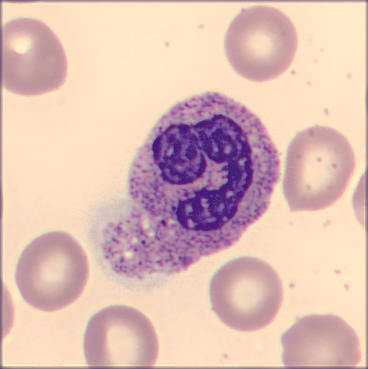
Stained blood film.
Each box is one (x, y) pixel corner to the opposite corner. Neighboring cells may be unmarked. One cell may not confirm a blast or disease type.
Neutrophil: (117, 88) to (276, 278)